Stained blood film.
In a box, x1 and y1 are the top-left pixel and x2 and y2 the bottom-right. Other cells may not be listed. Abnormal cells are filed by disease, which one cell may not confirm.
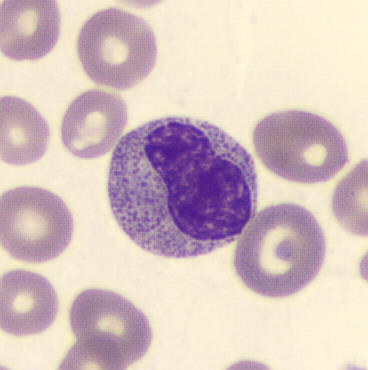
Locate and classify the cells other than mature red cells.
Metamyelocyte: x1=103 y1=114 x2=259 y2=262